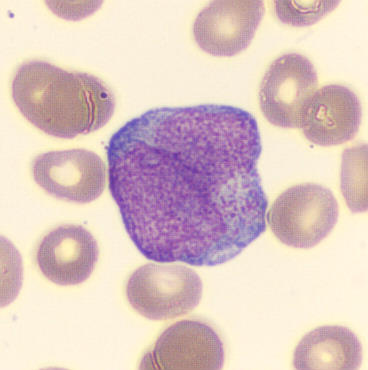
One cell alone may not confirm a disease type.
Blood smear, cell morphology.
Acute promyelocytic leukemia (AML-M3) cell.